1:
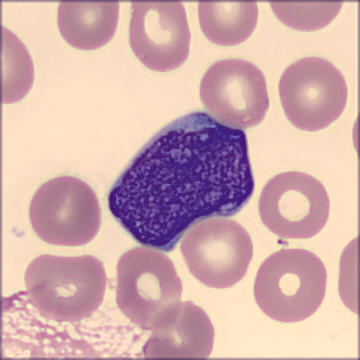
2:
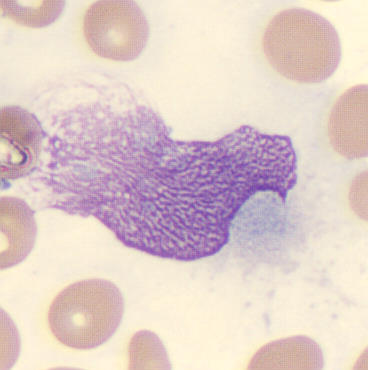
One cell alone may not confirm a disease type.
Separate pictures from peripheral blood smears.
1: undifferentiated blast
2: lysed cell